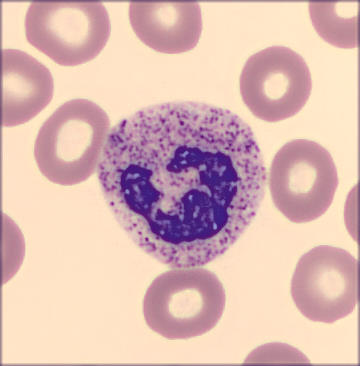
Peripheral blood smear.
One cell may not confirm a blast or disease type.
Neutrophil.